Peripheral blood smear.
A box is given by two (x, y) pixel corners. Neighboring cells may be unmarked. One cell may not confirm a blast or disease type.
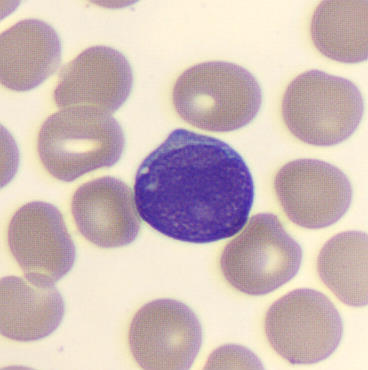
Myeloblast: (128, 123)-(259, 248)